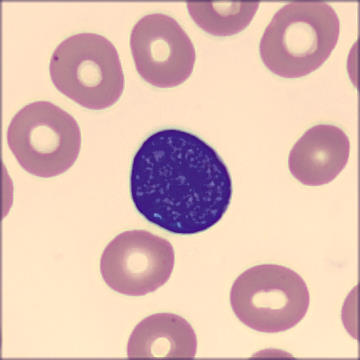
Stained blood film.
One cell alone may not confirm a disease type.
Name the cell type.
The cell is a lymphoblast.